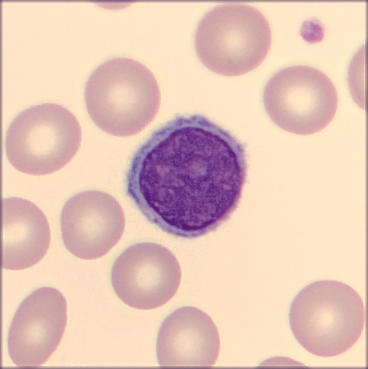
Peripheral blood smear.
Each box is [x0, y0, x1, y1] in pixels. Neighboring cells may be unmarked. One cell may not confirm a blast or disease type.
Marginal zone lymphoma cell: [125, 111, 247, 241]